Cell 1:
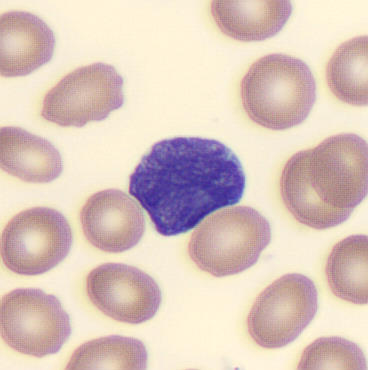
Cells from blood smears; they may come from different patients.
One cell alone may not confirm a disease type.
Lymphoblast.
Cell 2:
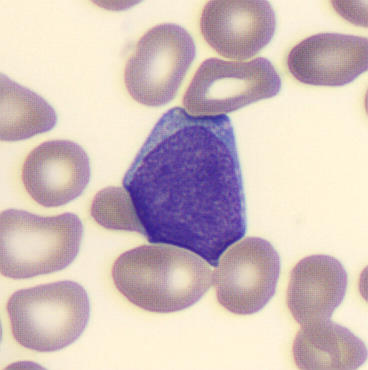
Undifferentiated blast.